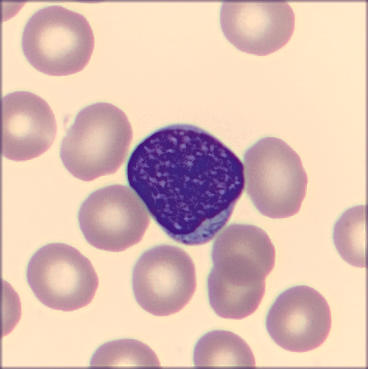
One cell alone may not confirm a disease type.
Microscope photo of a blood film.
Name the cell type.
The cell is a lymphoblast.